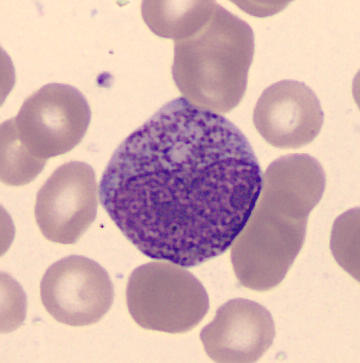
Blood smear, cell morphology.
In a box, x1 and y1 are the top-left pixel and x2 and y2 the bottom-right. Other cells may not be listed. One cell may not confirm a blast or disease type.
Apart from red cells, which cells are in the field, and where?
Promyelocyte: x1=97 y1=97 x2=264 y2=268